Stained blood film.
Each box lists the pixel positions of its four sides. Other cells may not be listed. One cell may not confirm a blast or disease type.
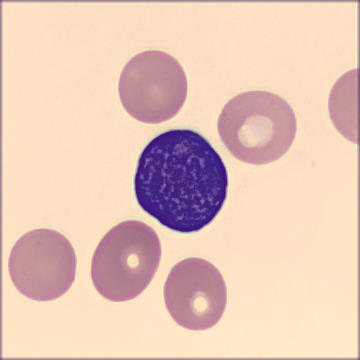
Lymphoblast: left=131, top=126, right=229, bottom=232